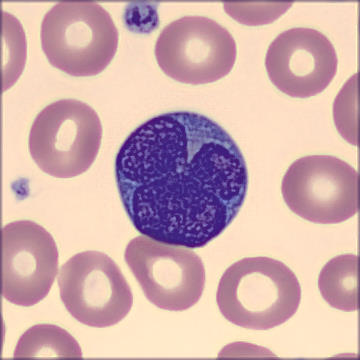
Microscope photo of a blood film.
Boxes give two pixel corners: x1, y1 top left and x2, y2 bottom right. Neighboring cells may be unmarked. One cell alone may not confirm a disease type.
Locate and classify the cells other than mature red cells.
Myeloblast: x1=113 y1=106 x2=251 y2=250